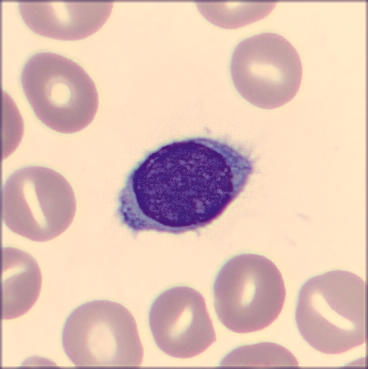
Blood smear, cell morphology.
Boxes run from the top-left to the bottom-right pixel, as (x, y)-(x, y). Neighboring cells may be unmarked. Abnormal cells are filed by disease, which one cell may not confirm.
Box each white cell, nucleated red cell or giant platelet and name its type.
Marginal zone lymphoma cell: (115, 134)-(254, 238)